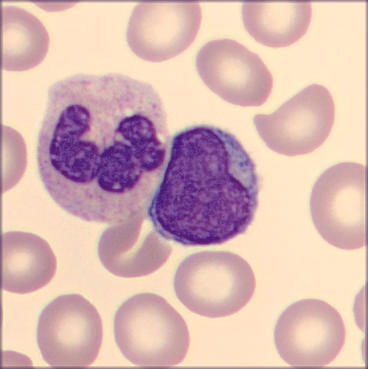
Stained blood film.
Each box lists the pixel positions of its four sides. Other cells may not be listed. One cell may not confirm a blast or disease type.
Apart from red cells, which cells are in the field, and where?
Neutrophil: left=26, top=65, right=162, bottom=249
Marginal zone lymphoma cell: left=148, top=123, right=260, bottom=249